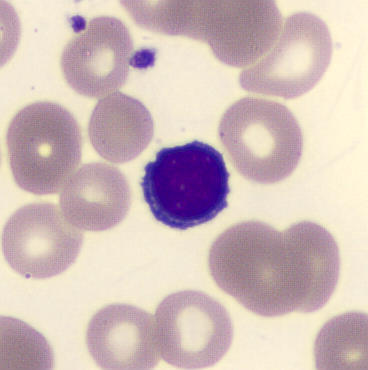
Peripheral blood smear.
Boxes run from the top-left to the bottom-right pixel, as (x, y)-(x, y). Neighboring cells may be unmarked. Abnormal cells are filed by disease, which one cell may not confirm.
(141, 137)-(230, 230): lymphocyte